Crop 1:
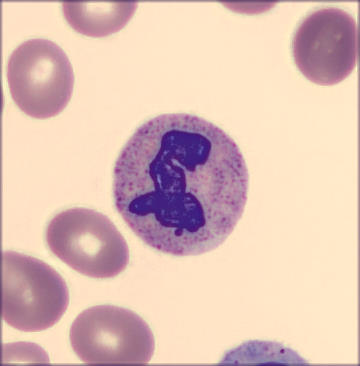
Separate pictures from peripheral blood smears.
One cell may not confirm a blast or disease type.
Neutrophil.
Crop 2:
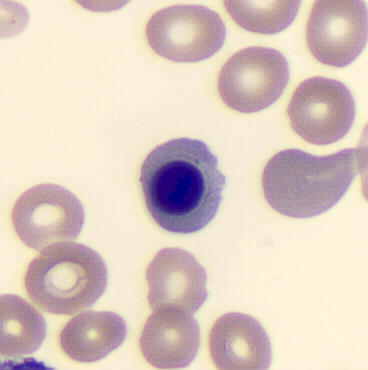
Erythroblast.
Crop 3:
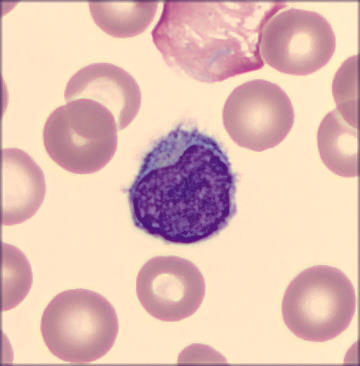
Chronic lymphocytic leukemia cell.